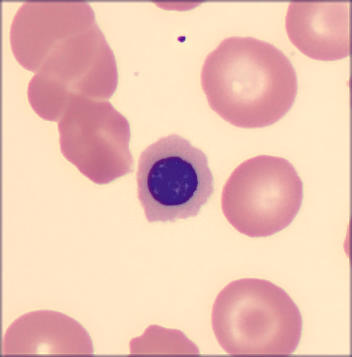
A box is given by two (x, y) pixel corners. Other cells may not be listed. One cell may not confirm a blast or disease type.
Peripheral blood smear.
(133, 134)-(215, 222): erythroblast